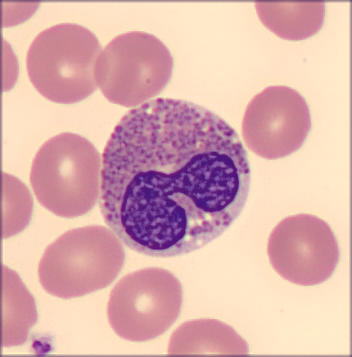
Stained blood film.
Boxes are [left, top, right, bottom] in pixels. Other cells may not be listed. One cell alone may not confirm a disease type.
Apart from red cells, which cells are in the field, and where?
Eosinophil: [98, 95, 251, 259]